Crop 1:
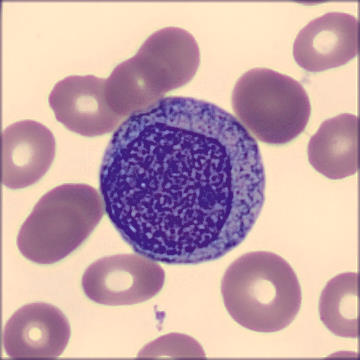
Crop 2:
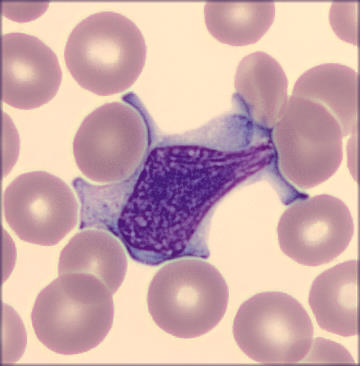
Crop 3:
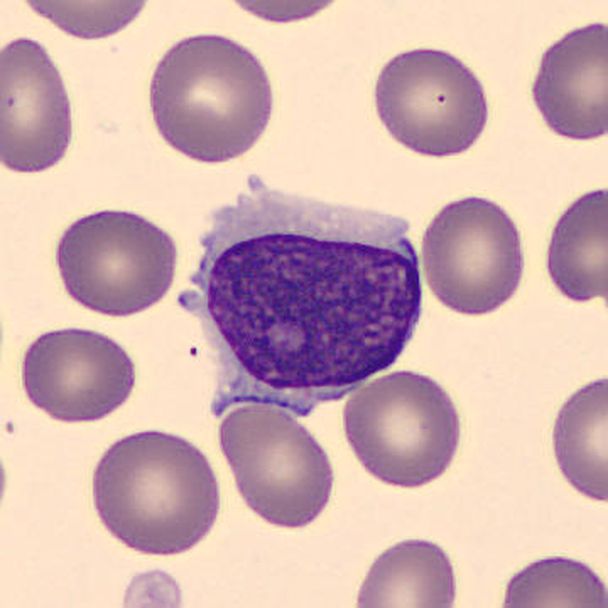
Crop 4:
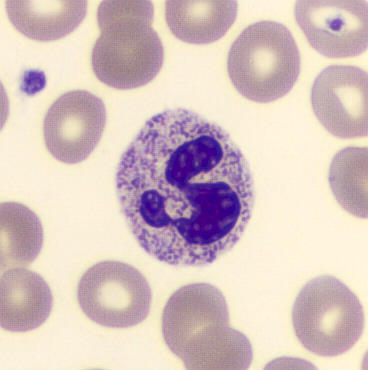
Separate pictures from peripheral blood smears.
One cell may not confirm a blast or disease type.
Crop 1: acute promyelocytic leukemia (AML-M3) cell
Crop 2: hyperbasophilic/activated lymphocyte
Crop 3: marginal zone lymphoma cell
Crop 4: neutrophil